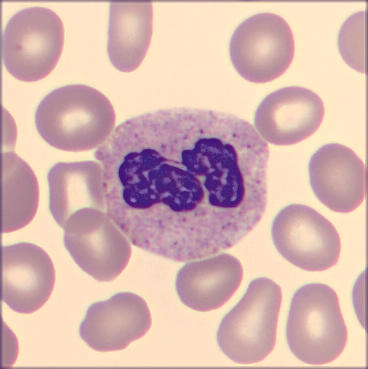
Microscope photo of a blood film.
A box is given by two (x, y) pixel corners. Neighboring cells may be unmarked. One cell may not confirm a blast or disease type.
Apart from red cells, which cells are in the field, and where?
Neutrophil: (98, 103)-(272, 262)